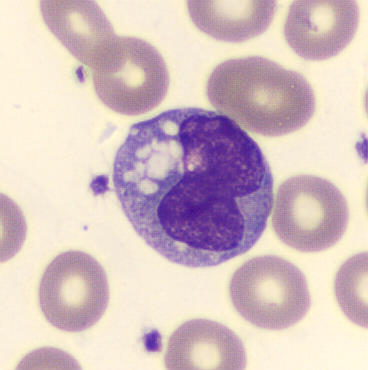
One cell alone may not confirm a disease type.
Stained blood film.
Cell type: monocyte.